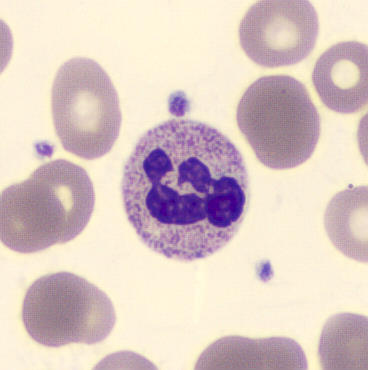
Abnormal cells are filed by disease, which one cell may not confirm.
Peripheral blood smear.
Neutrophil.